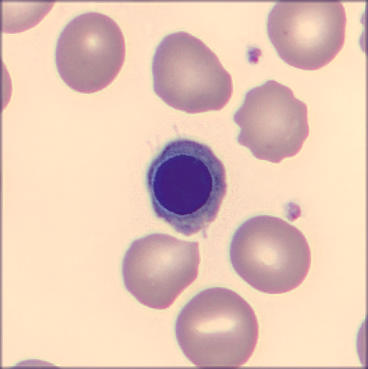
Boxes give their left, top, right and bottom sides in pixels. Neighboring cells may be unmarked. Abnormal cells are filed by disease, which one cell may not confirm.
Peripheral blood smear.
left=145, top=136, right=227, bottom=235: erythroblast